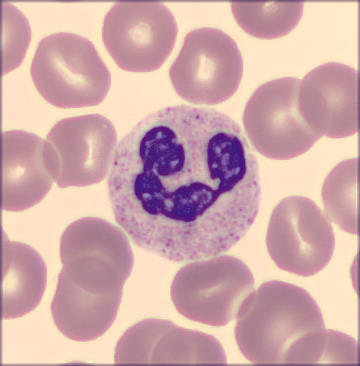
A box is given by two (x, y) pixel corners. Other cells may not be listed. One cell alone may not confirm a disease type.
Peripheral blood smear.
Neutrophil: (107, 103)-(261, 263)